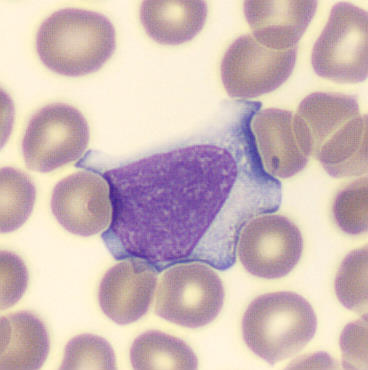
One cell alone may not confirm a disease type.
Blood smear, cell morphology.
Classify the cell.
This is a hyperbasophilic/activated lymphocyte.